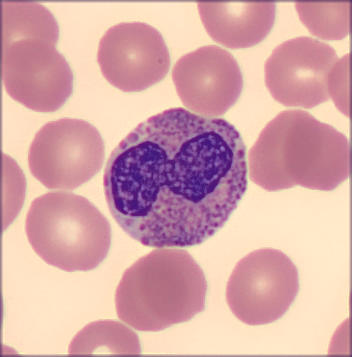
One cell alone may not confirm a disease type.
Blood smear, cell morphology.
Eosinophil.